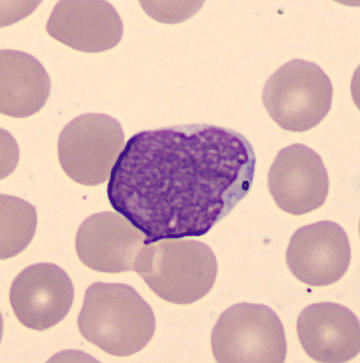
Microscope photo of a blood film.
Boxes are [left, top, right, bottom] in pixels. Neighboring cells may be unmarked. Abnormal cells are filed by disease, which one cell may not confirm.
[106, 120, 256, 241]: mantle cell lymphoma cell